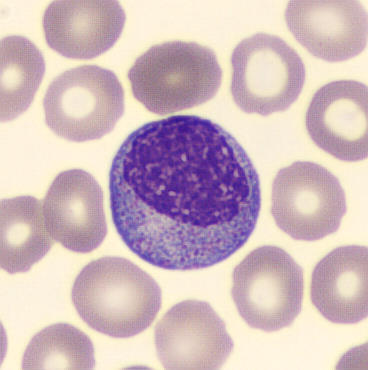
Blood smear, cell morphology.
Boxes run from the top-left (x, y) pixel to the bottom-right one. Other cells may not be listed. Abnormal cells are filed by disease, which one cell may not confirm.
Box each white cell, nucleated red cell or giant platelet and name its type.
Promyelocyte: (104, 112) to (264, 273)